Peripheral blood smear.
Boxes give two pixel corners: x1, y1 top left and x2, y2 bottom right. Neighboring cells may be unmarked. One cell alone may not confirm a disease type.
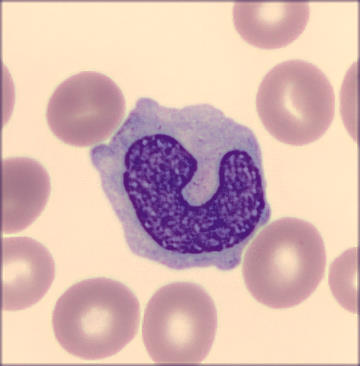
Monocyte: x1=90 y1=98 x2=271 y2=273